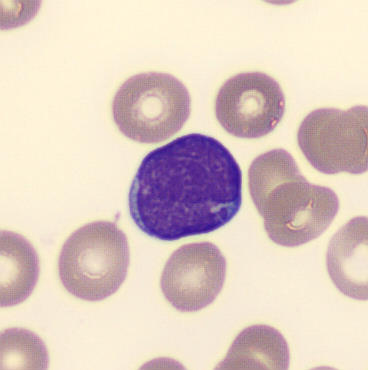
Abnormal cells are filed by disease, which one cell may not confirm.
Stained blood film.
Lymphoblast.